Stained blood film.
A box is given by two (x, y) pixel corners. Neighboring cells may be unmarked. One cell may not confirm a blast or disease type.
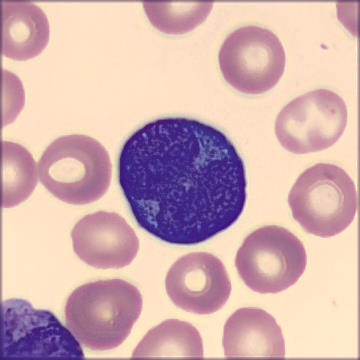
Acute promyelocytic leukemia (AML-M3) cell: (116, 113)-(251, 247)